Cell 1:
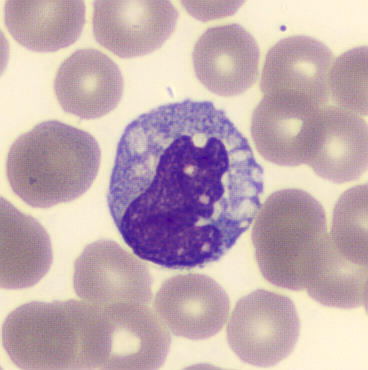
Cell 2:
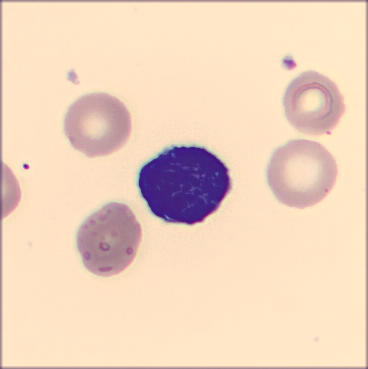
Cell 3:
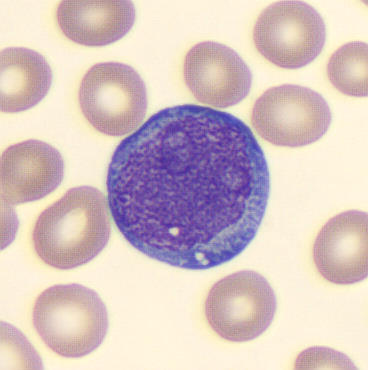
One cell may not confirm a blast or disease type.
Stained blood films; one typed cell per picture, not always from one patient.
Cell 1: monocyte
Cell 2: lymphoblast
Cell 3: undifferentiated blast